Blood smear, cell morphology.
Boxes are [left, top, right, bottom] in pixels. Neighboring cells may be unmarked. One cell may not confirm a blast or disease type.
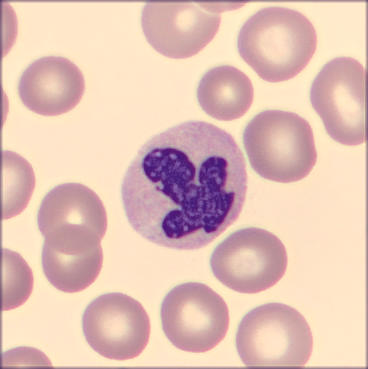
Neutrophil: [120, 120, 248, 251]